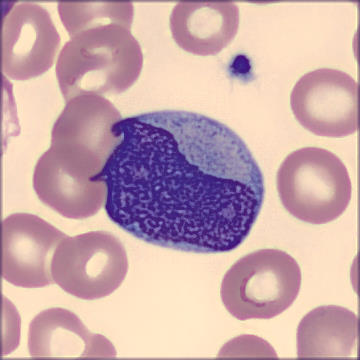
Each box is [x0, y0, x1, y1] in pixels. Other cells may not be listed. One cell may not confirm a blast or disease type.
Stained blood film.
[100, 106, 266, 256]: myeloblast